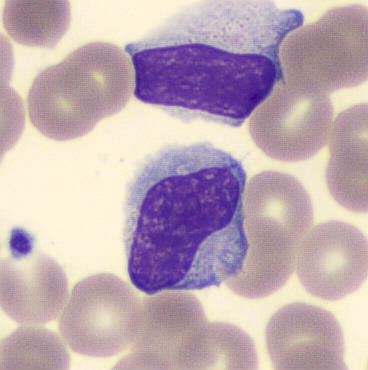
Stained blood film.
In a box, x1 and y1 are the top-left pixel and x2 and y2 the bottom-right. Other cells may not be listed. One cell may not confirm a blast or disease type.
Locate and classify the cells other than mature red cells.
Hyperbasophilic/activated lymphocyte: x1=121 y1=140 x2=250 y2=295
Hyperbasophilic/activated lymphocyte: x1=124 y1=0 x2=299 y2=129